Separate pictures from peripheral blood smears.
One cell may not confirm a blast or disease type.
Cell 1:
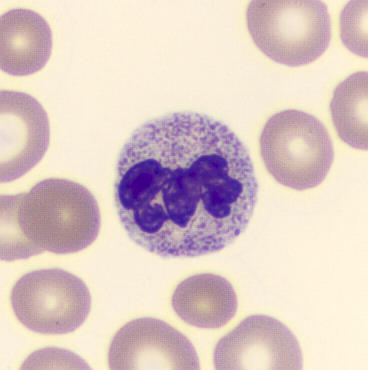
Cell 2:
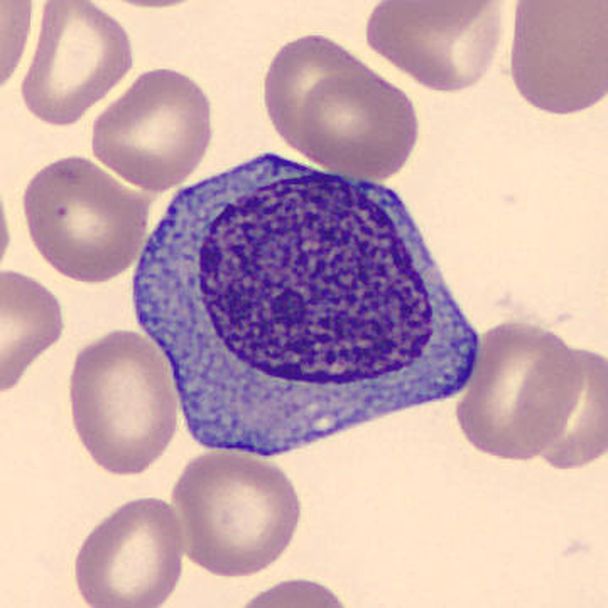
Cell 1: neutrophil
Cell 2: monoblast